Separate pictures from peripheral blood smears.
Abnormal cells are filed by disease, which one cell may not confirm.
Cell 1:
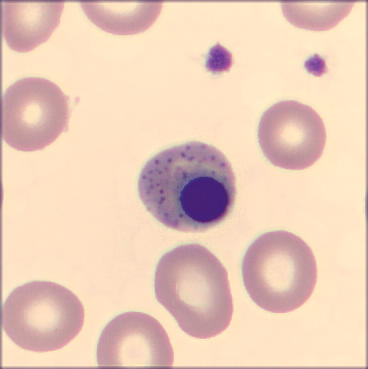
Erythroblast.
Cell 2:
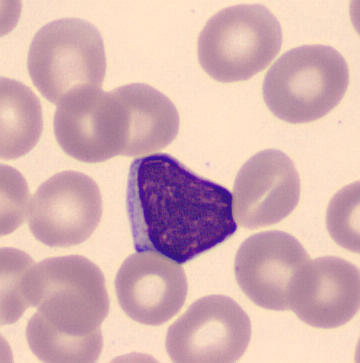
Chronic lymphocytic leukemia cell.
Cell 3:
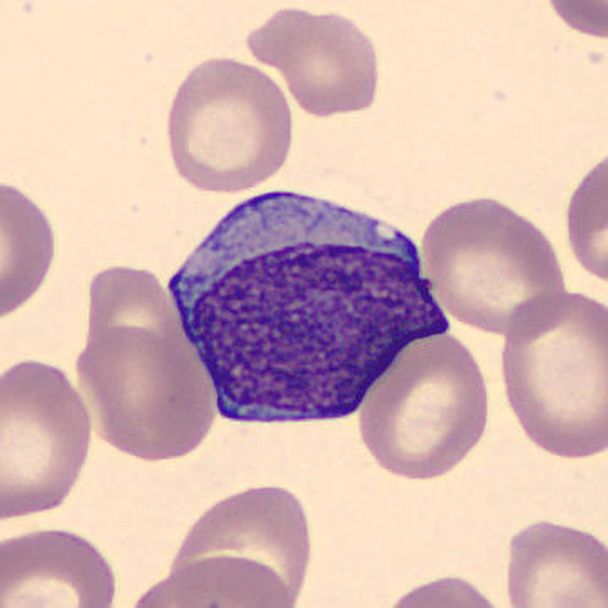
Myeloblast.
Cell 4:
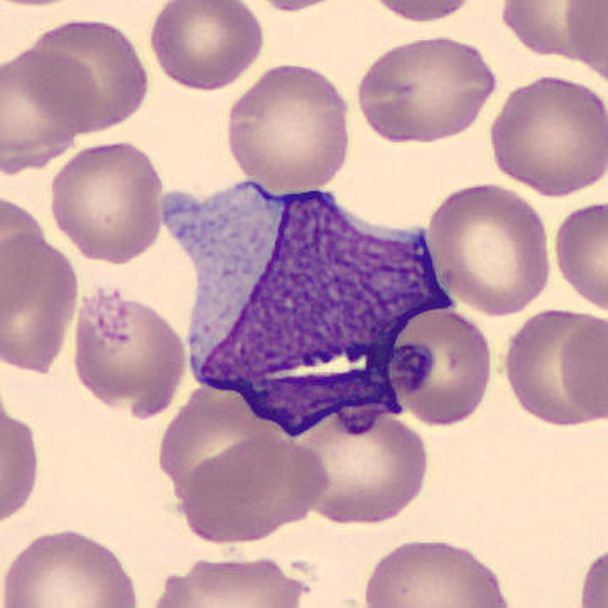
Myeloblast.